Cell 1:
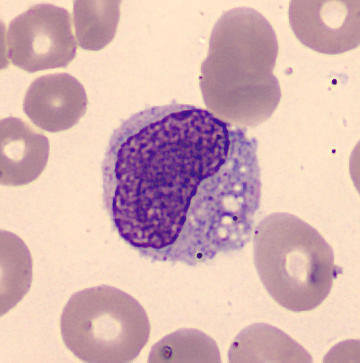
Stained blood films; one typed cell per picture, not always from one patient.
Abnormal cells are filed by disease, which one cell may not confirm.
Monoblast.
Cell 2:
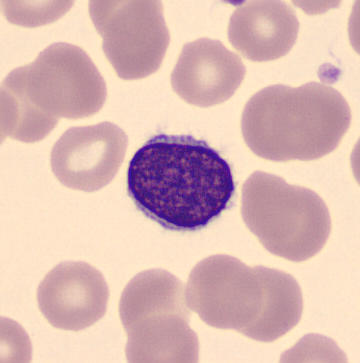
Marginal zone lymphoma cell.